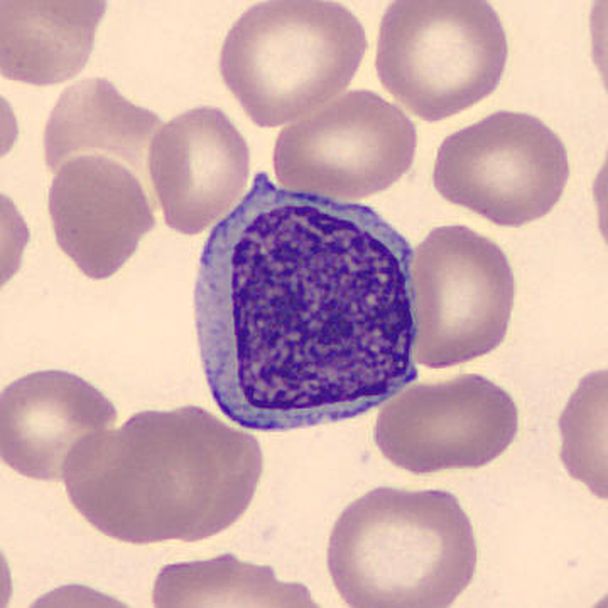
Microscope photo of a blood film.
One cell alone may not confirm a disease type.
Myeloblast.